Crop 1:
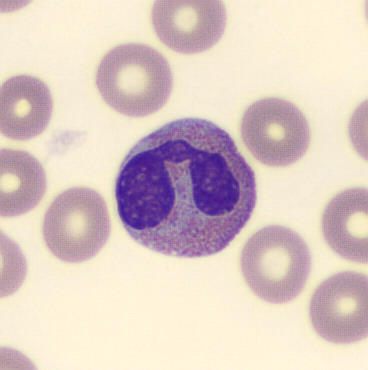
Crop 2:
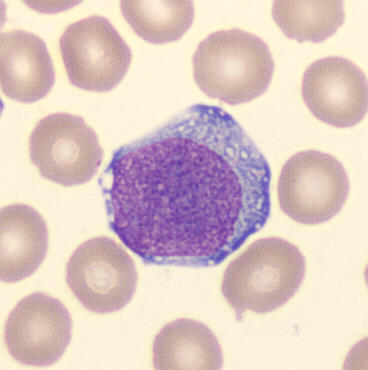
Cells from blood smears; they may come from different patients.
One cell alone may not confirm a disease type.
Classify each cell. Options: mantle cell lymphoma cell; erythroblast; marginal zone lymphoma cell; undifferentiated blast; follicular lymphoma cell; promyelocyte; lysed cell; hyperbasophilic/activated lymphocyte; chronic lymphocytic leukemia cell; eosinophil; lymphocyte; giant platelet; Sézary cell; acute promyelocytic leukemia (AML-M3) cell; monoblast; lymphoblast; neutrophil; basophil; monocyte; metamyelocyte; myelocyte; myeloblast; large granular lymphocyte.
Crop 1: eosinophil
Crop 2: monoblast